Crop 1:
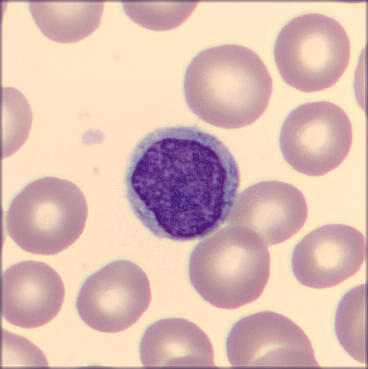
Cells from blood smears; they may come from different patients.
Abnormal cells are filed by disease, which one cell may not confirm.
Lymphocyte.
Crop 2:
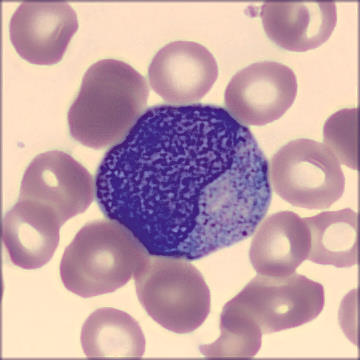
Promyelocyte.